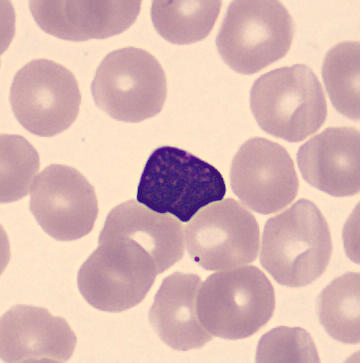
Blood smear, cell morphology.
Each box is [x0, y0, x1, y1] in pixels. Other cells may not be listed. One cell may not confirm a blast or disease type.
[133, 143, 225, 221]: follicular lymphoma cell